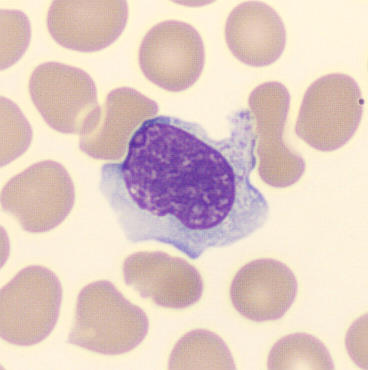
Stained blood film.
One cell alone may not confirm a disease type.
Cell type: hyperbasophilic/activated lymphocyte.